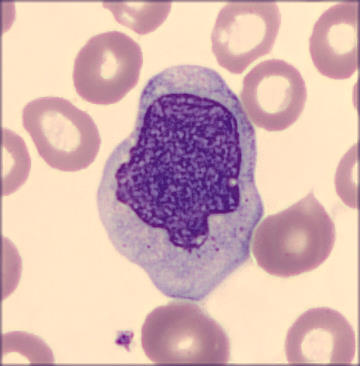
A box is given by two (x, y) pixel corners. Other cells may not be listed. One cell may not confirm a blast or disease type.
Blood smear, cell morphology.
(98, 60)-(264, 300): monocyte